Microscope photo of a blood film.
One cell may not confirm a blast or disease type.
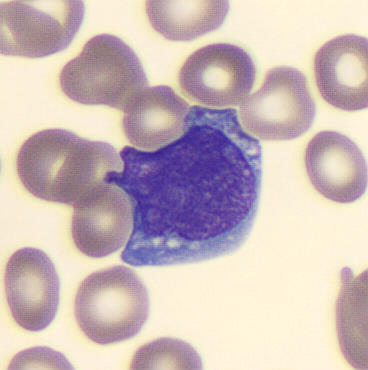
Classified as a myeloblast.